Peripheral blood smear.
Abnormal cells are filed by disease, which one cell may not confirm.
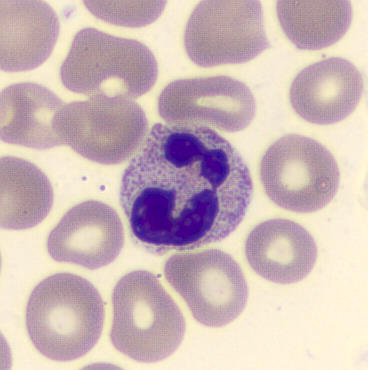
Neutrophil.